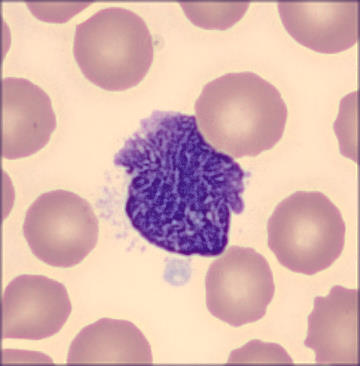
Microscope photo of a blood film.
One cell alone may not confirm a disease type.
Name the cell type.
Lysed cell.